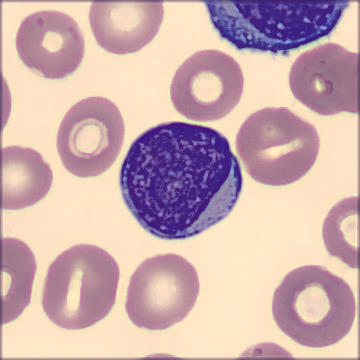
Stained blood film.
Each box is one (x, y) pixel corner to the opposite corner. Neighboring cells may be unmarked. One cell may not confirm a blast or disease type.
Mantle cell lymphoma cell: (118, 120) to (243, 242)